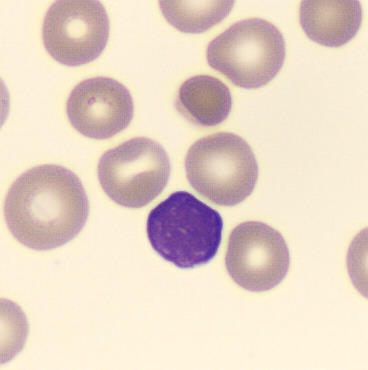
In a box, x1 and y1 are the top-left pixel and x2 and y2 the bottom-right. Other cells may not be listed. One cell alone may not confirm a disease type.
Peripheral blood smear.
x1=144 y1=190 x2=225 y2=270: follicular lymphoma cell